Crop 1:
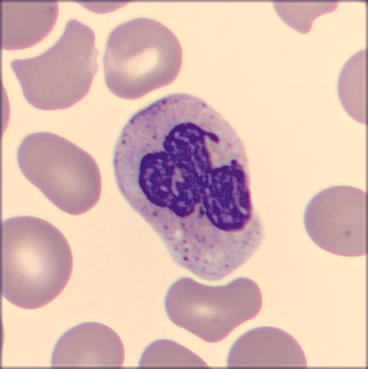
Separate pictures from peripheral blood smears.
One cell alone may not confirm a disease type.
Neutrophil.
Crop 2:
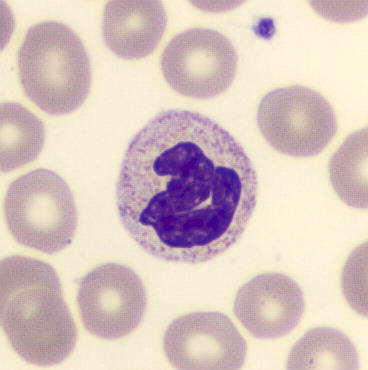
Neutrophil.
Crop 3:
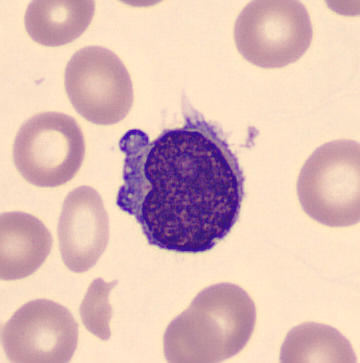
Myeloblast.
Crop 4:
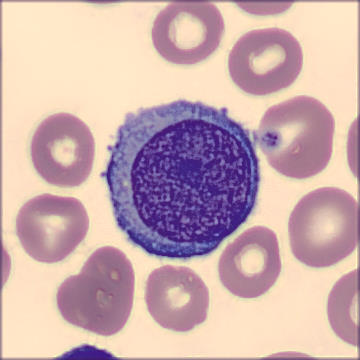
Mantle cell lymphoma cell.